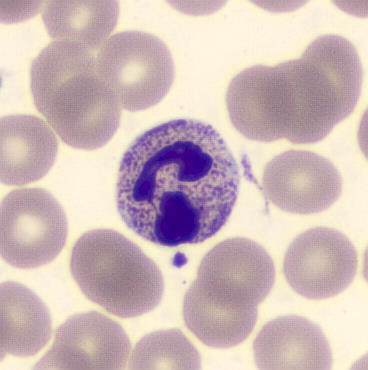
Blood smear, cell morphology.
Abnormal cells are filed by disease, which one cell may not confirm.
Cell type: neutrophil.